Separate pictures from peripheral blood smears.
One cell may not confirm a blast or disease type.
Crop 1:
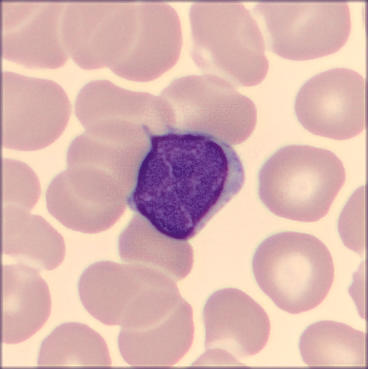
Lymphocyte.
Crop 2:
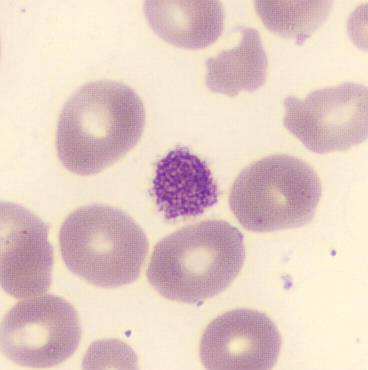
Giant platelet.
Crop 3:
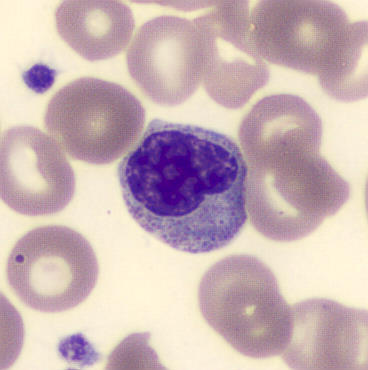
Metamyelocyte.
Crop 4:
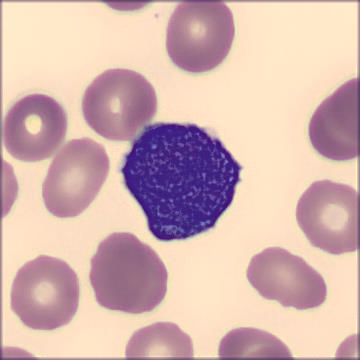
Acute promyelocytic leukemia (AML-M3) cell.
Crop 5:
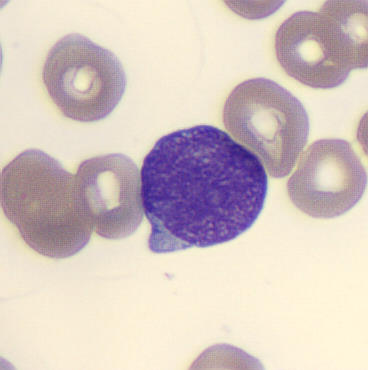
Myeloblast.
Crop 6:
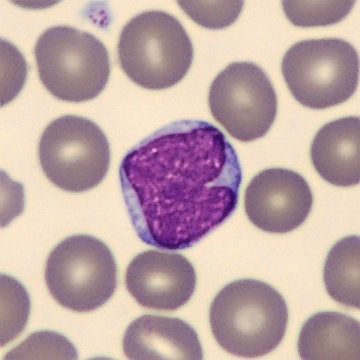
Follicular lymphoma cell.
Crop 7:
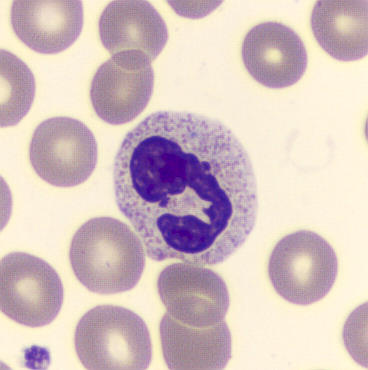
Neutrophil.
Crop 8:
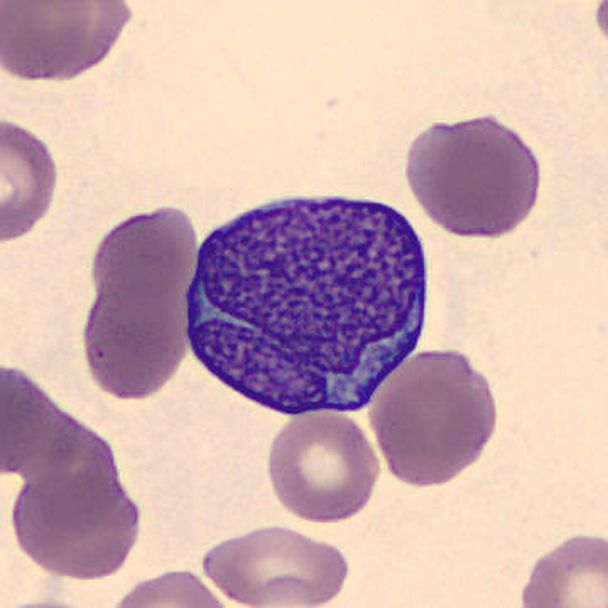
Myeloblast.